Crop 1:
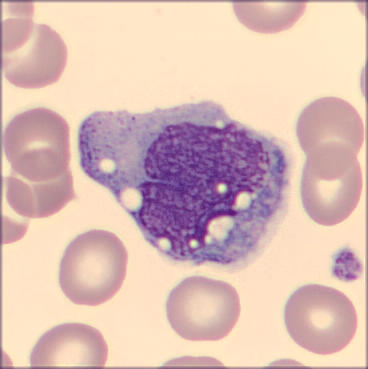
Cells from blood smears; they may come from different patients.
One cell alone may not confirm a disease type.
Monocyte.
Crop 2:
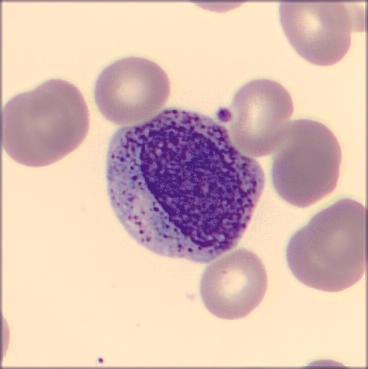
Myelocyte.
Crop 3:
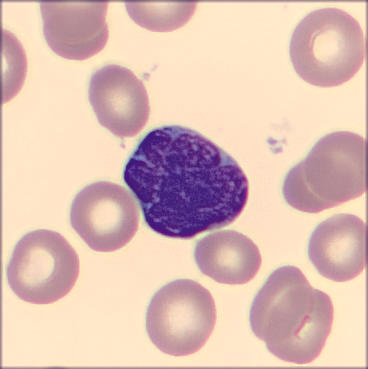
Lymphoblast.